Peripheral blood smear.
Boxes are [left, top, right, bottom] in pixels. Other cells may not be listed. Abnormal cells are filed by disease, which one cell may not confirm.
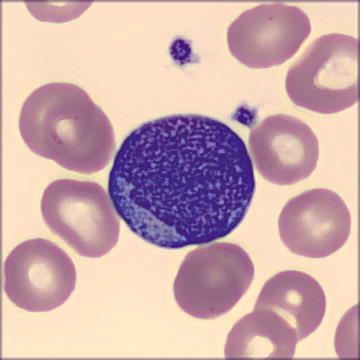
[107, 112, 257, 252]: myeloblast